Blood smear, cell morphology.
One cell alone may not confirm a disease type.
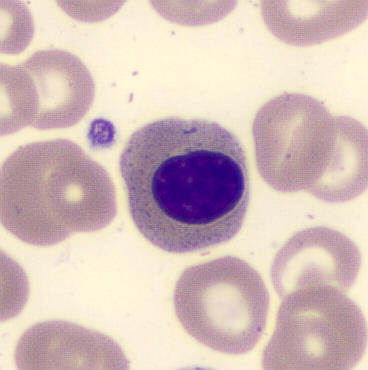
Erythroblast.